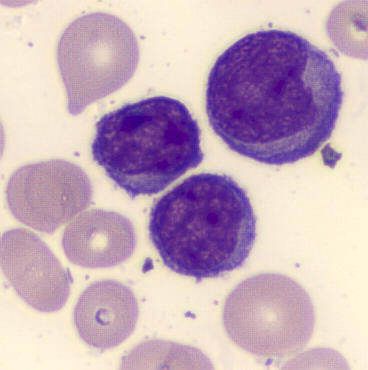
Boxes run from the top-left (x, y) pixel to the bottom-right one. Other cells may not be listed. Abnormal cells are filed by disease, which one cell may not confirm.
Stained blood film.
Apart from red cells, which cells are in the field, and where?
3 cells are marked: lymphoblast (3).
Lymphoblast: (90, 92) to (205, 197)
Lymphoblast: (147, 172) to (259, 280)
Lymphoblast: (201, 27) to (344, 168)